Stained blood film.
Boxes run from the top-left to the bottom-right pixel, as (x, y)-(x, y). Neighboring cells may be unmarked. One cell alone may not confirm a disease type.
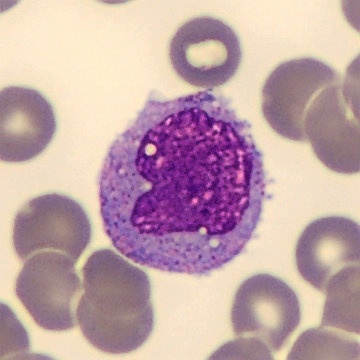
Monocyte: (96, 87)-(267, 280)